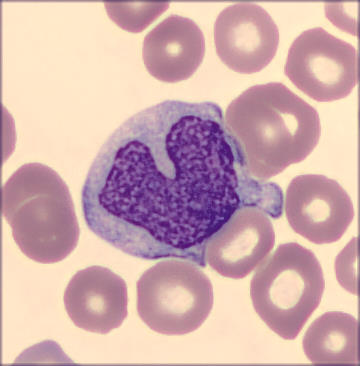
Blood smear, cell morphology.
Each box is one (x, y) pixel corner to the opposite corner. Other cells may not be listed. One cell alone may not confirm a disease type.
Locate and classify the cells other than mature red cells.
Monocyte: (79, 97) to (244, 262)